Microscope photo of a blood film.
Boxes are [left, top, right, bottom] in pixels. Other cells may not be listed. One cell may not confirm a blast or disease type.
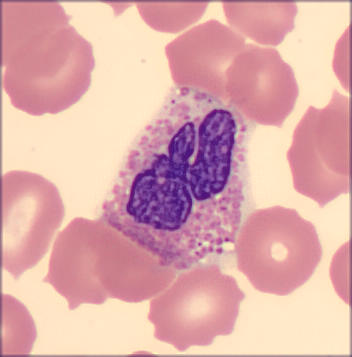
Eosinophil: [103, 83, 251, 271]